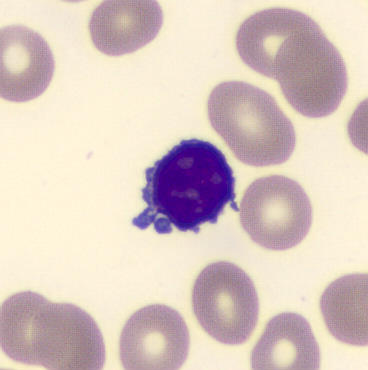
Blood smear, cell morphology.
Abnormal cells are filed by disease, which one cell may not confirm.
The cell is a lymphocyte.